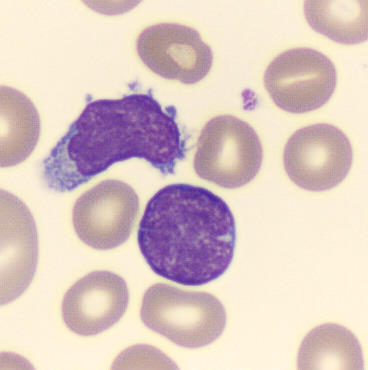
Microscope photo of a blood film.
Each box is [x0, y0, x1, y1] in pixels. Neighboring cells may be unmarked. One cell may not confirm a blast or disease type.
[42, 87, 189, 193]: lymphocyte
[136, 180, 240, 286]: follicular lymphoma cell